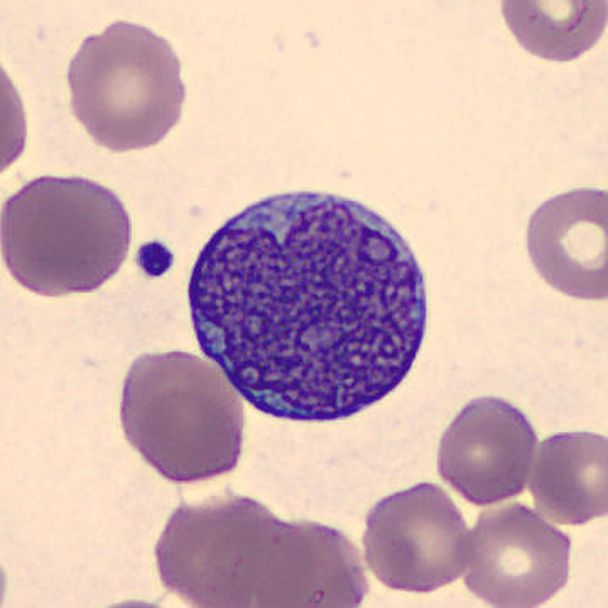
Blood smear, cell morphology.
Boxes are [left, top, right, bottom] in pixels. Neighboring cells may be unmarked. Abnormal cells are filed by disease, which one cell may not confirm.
[185, 188, 433, 428]: myeloblast